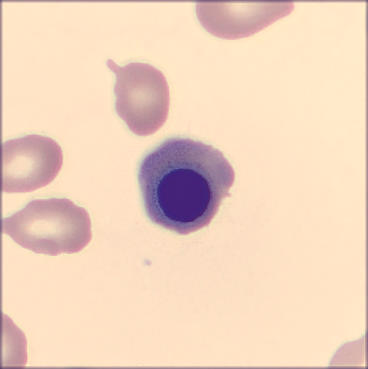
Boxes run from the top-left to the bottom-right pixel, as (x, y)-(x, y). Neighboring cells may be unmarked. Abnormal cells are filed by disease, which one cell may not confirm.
Microscope photo of a blood film.
Erythroblast: (135, 136)-(233, 235)